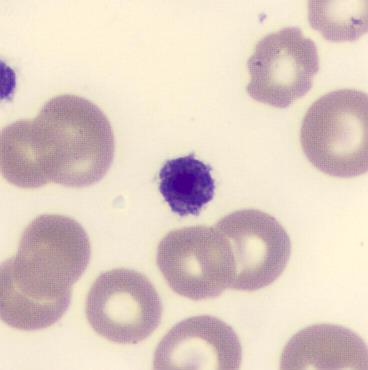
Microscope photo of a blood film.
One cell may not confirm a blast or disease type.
Giant platelet.